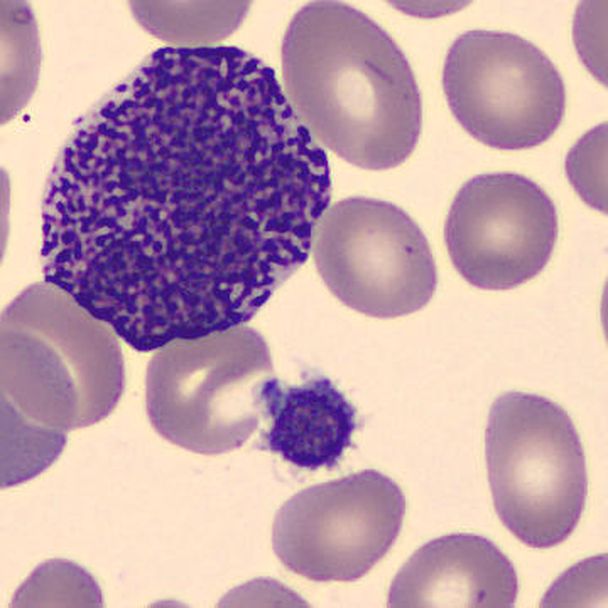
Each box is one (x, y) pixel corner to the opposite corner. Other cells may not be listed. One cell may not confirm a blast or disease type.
Peripheral blood smear.
(263, 374) to (360, 468): giant platelet